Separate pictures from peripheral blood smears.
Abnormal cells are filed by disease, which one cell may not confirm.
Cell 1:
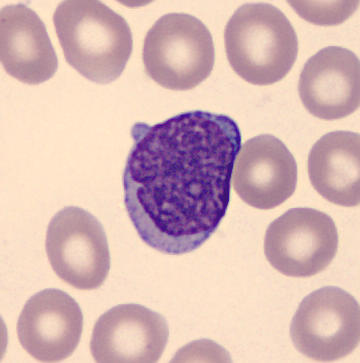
Lymphoblast.
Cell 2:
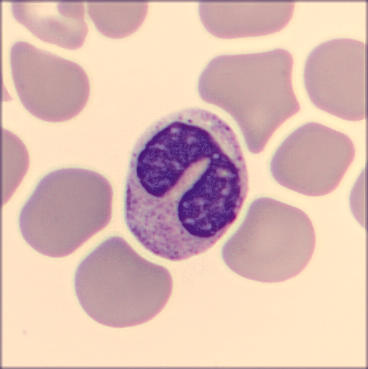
Neutrophil.
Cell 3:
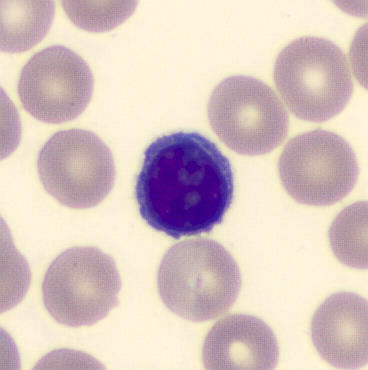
Lymphocyte.
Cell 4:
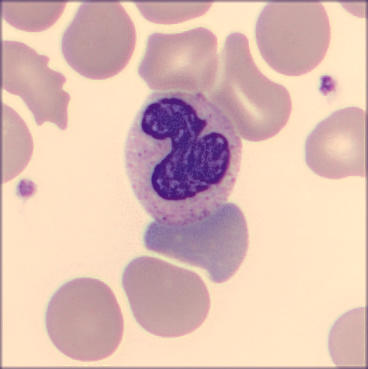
Neutrophil.